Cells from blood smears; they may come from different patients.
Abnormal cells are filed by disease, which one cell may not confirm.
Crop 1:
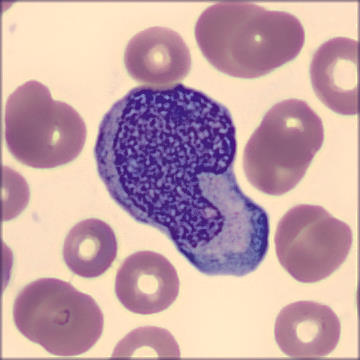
Acute promyelocytic leukemia (AML-M3) cell.
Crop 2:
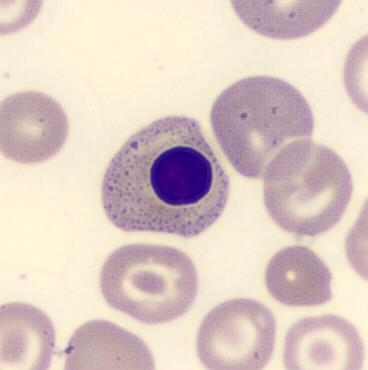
Erythroblast.
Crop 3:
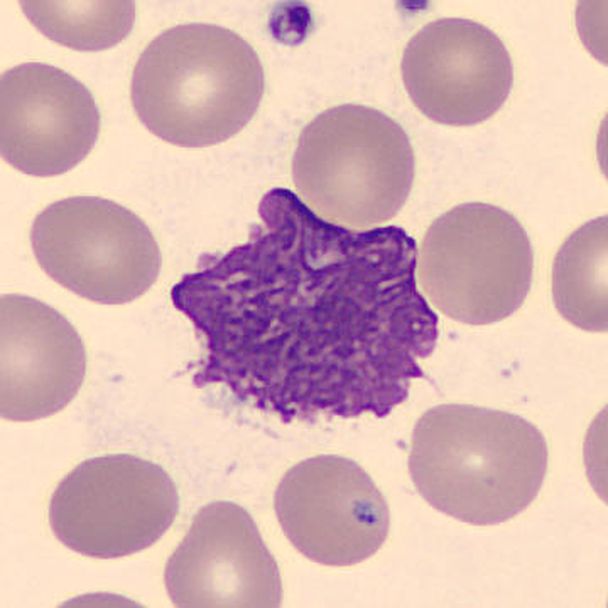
Lysed cell.
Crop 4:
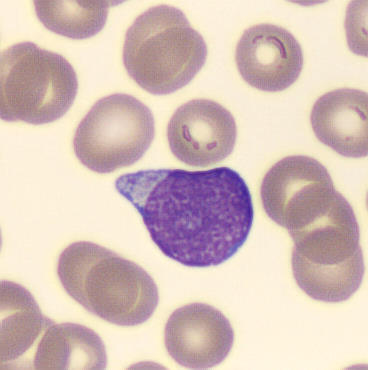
Lymphoblast.
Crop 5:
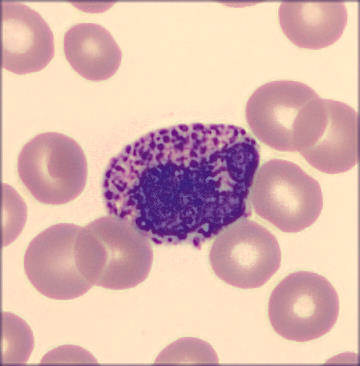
Basophil.
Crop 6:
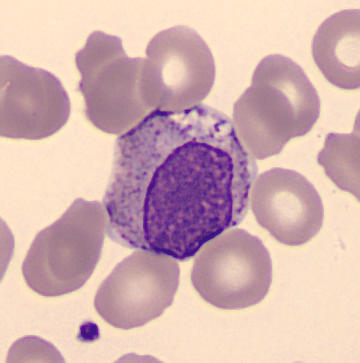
Myelocyte.